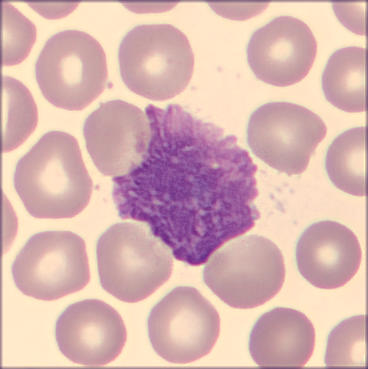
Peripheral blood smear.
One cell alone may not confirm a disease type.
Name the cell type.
This is a lysed cell.